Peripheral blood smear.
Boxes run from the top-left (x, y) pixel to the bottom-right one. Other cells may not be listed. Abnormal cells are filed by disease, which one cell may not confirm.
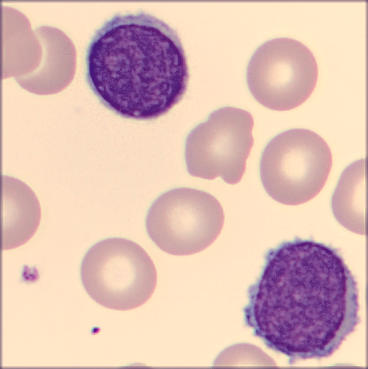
(85, 8) to (188, 120): marginal zone lymphoma cell
(242, 235) to (360, 365): marginal zone lymphoma cell